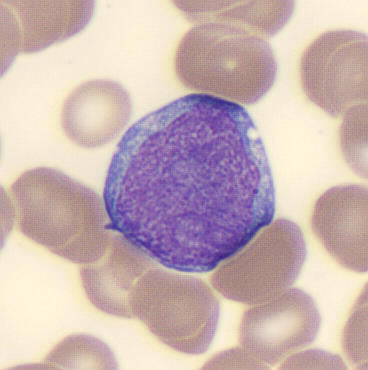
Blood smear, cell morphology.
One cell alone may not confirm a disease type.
Cell type: monoblast.